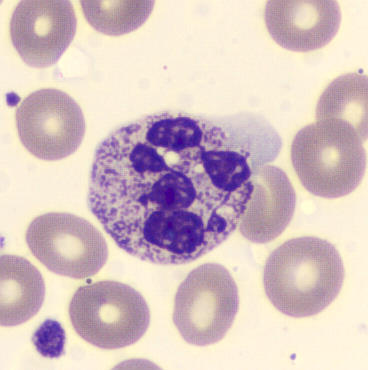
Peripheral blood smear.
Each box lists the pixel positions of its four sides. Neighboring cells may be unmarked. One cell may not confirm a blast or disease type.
Neutrophil: left=86, top=107, right=265, bottom=268